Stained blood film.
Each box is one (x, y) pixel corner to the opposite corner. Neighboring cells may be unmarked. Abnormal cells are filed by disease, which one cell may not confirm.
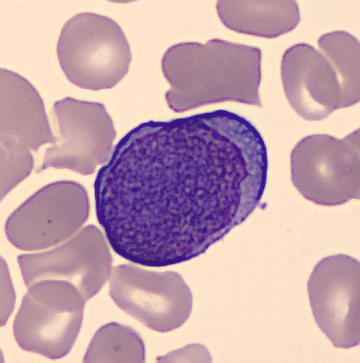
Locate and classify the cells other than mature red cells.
Myeloblast: (91, 110) to (270, 269)